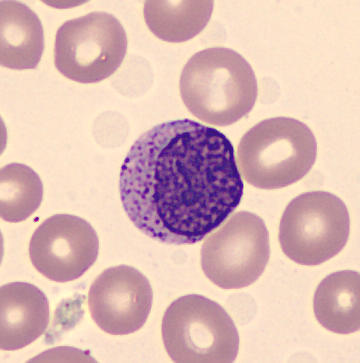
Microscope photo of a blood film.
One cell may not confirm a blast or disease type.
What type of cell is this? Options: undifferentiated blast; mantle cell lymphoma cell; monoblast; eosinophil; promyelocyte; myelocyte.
Myelocyte.